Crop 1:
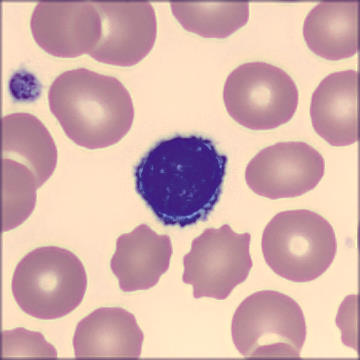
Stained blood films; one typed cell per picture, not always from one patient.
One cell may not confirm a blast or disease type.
Chronic lymphocytic leukemia cell.
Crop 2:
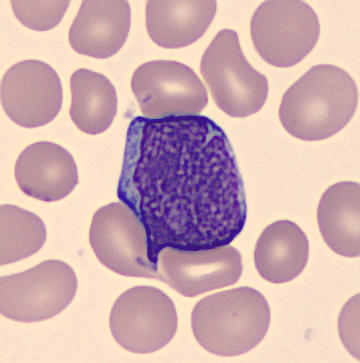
Lymphoblast.
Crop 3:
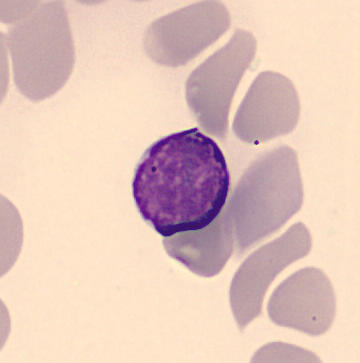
Follicular lymphoma cell.
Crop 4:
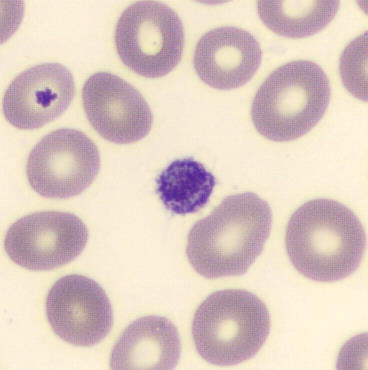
Giant platelet.
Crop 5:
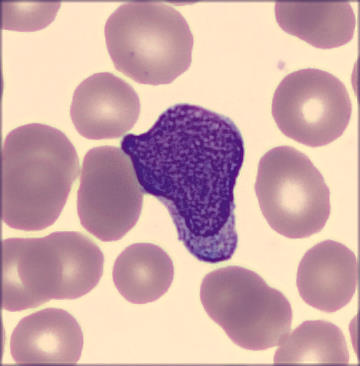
Acute promyelocytic leukemia (AML-M3) cell.
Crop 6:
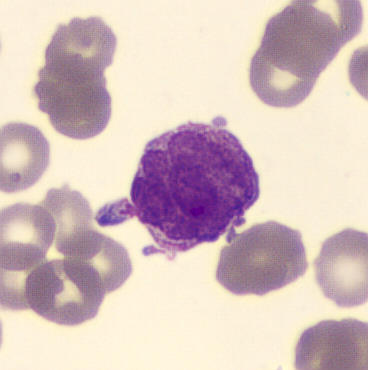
Acute promyelocytic leukemia (AML-M3) cell.